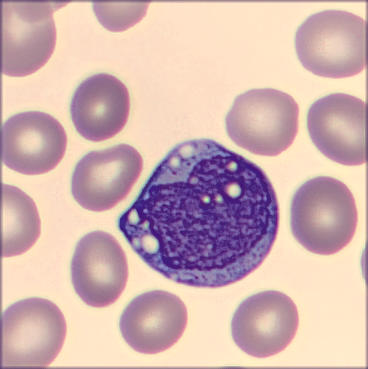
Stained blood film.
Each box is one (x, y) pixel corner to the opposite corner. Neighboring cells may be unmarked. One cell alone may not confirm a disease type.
Monocyte: (116, 136) to (280, 290)